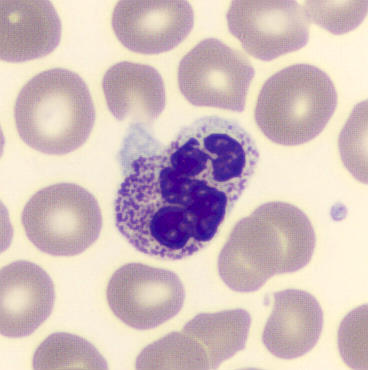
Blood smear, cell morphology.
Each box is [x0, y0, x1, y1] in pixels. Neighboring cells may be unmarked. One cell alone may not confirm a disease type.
Neutrophil: [112, 116, 259, 263]